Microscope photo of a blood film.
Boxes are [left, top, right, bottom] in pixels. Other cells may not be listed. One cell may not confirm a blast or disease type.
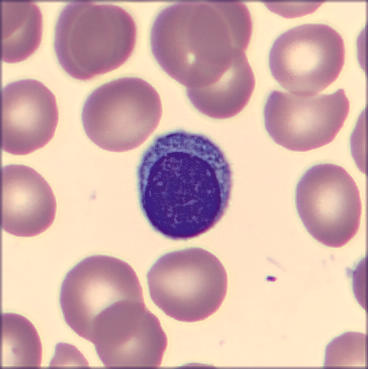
Lymphocyte: [135, 128, 233, 239]